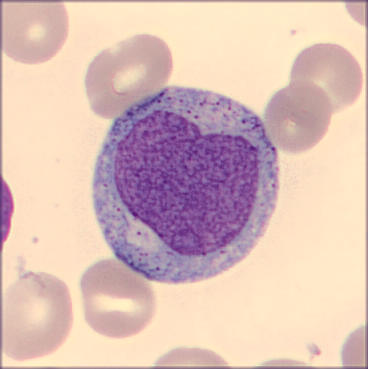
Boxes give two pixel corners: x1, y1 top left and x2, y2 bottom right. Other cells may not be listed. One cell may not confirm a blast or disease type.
Stained blood film.
x1=1 y1=163 x2=15 y2=266: monoblast
x1=89 y1=82 x2=281 y2=286: monoblast